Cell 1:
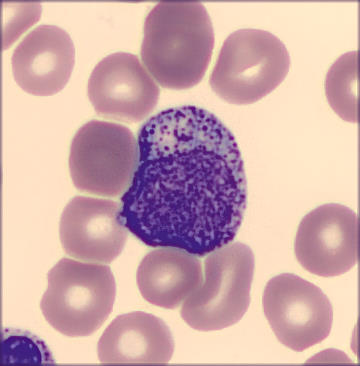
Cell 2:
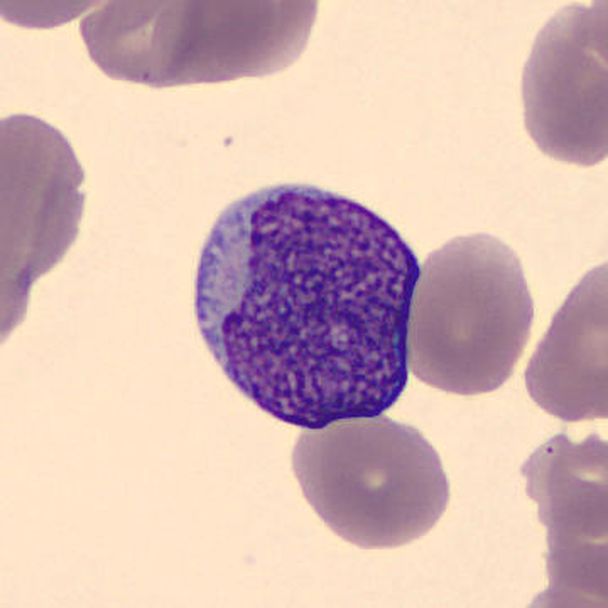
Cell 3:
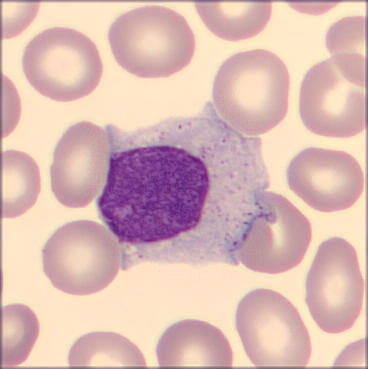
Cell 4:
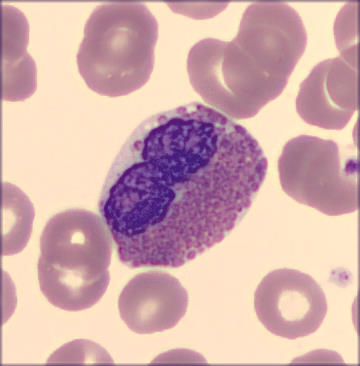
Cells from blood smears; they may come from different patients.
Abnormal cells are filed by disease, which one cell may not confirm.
Cell 1: myelocyte
Cell 2: myeloblast
Cell 3: large granular lymphocyte
Cell 4: eosinophil